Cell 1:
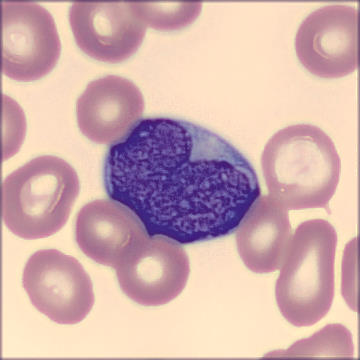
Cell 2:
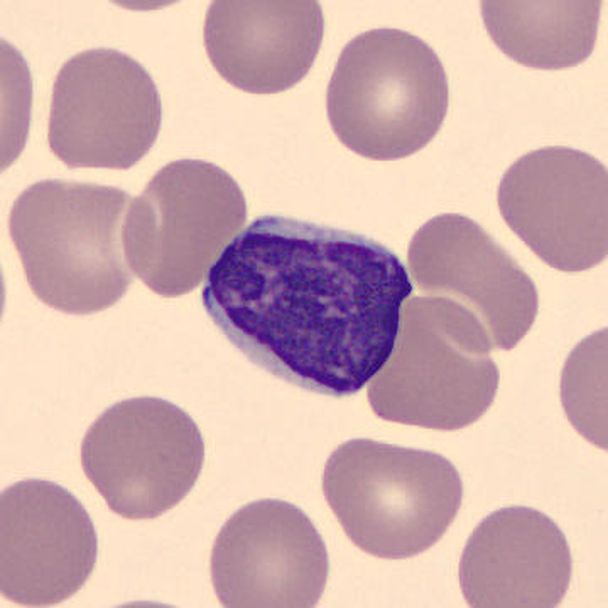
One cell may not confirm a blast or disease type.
Stained blood films; one typed cell per picture, not always from one patient.
Cell 1: undifferentiated blast
Cell 2: chronic lymphocytic leukemia cell